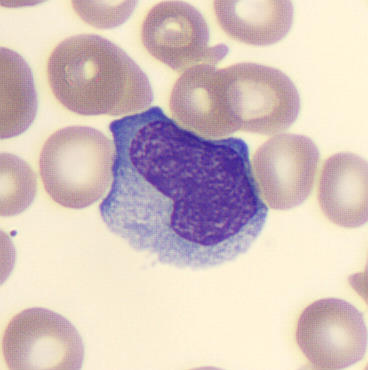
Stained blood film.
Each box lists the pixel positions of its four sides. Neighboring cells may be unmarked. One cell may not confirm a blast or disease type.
Hyperbasophilic/activated lymphocyte: left=95, top=104, right=270, bottom=273